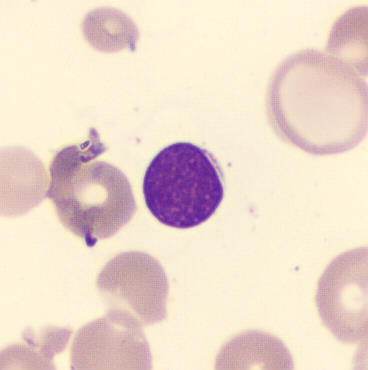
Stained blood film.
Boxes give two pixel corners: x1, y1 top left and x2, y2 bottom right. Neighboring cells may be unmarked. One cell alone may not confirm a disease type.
Follicular lymphoma cell: x1=141 y1=137 x2=225 y2=231